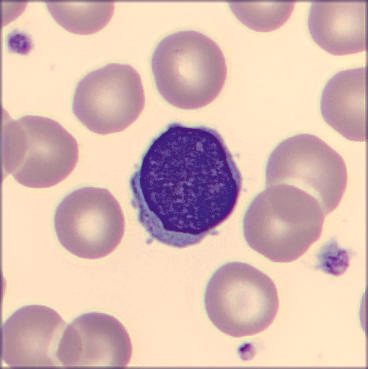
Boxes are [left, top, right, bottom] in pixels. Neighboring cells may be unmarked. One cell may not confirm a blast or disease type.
Microscope photo of a blood film.
[128, 121, 242, 248]: lymphocyte